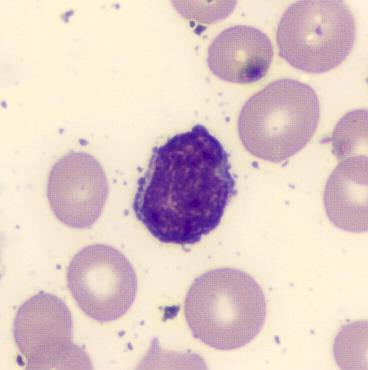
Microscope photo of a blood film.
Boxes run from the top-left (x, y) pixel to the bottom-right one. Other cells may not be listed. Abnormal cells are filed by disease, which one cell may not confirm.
(133, 122) to (238, 247): lymphoblast